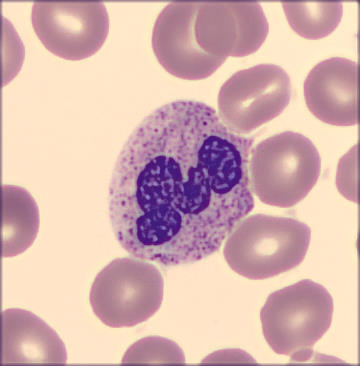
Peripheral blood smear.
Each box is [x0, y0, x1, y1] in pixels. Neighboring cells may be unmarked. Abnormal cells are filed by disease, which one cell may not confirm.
[106, 100, 255, 267]: neutrophil